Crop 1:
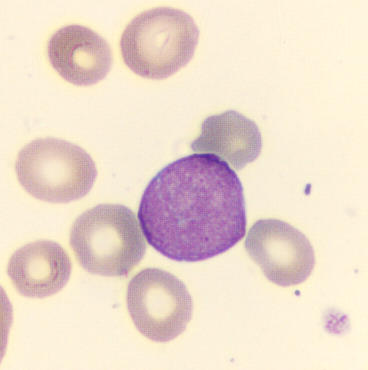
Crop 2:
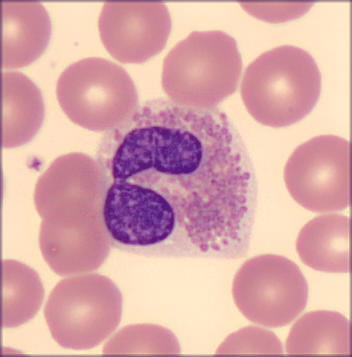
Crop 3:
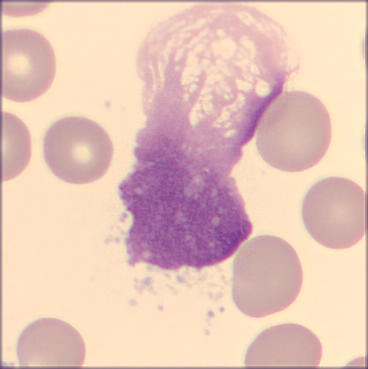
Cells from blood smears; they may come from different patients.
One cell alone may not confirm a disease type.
Crop 1: lymphoblast
Crop 2: eosinophil
Crop 3: lysed cell